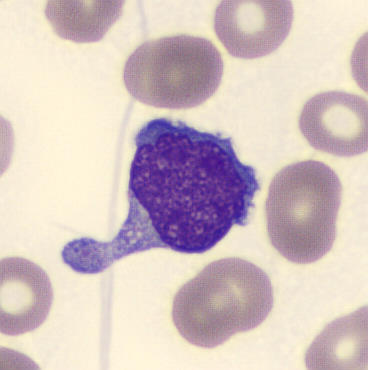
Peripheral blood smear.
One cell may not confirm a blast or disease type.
Cell type: undifferentiated blast.